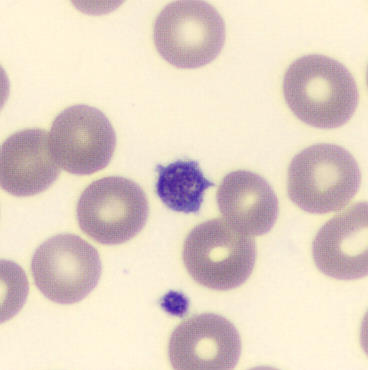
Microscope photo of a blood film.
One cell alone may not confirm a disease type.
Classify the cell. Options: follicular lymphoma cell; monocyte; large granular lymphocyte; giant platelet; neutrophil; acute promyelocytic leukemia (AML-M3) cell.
The cell is a giant platelet.